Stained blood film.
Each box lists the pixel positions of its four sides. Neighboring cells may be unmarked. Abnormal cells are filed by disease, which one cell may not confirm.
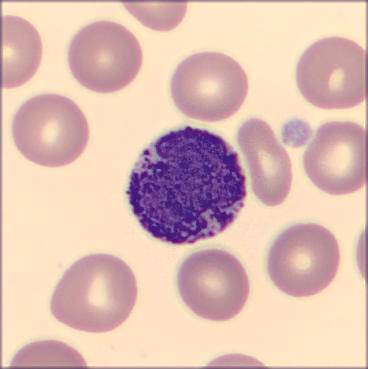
left=124, top=124, right=248, bottom=247: basophil